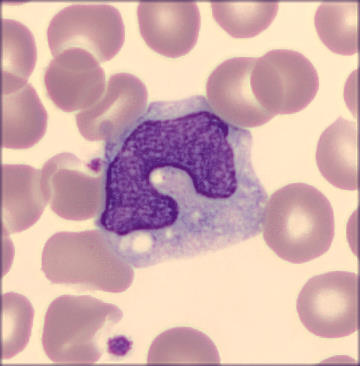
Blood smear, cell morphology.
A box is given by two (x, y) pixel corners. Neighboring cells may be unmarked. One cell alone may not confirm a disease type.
Monocyte: (93, 94)-(267, 266)